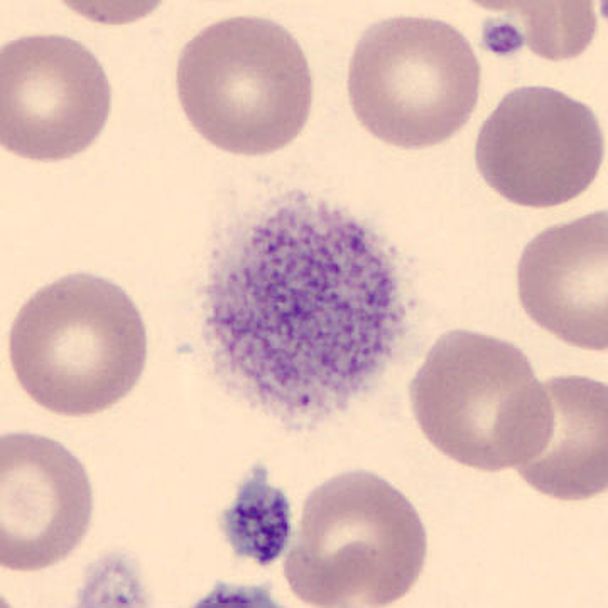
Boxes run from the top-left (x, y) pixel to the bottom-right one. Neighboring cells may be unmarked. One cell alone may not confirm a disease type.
Peripheral blood smear.
Giant platelet: (200, 194) to (406, 432)